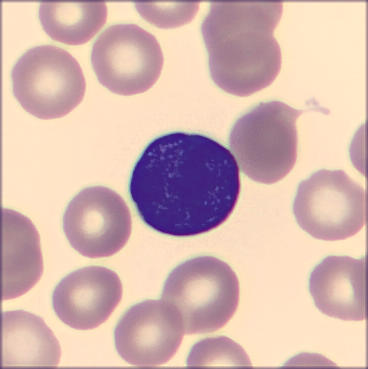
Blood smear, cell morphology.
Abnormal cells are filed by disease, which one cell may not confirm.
Lymphoblast.